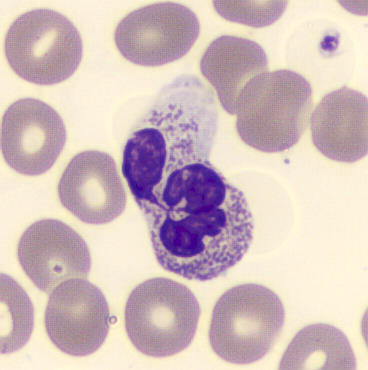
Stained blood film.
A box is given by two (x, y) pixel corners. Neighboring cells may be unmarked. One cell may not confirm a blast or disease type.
Neutrophil: (119, 73)-(255, 285)